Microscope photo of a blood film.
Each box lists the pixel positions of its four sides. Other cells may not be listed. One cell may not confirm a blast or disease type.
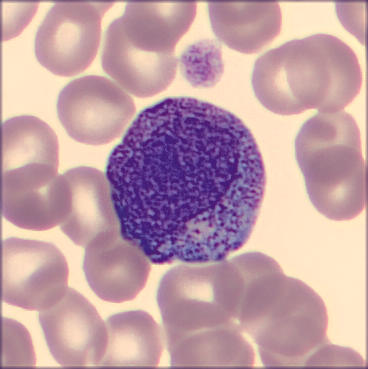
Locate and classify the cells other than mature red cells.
Myelocyte: left=104, top=95, right=266, bottom=265